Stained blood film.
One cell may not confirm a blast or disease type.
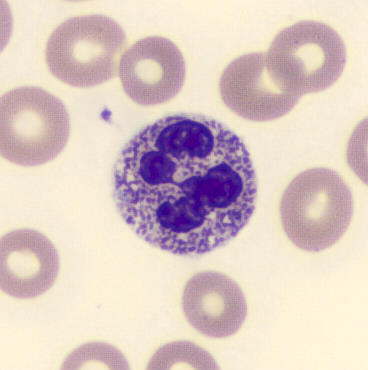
Classified as a neutrophil.